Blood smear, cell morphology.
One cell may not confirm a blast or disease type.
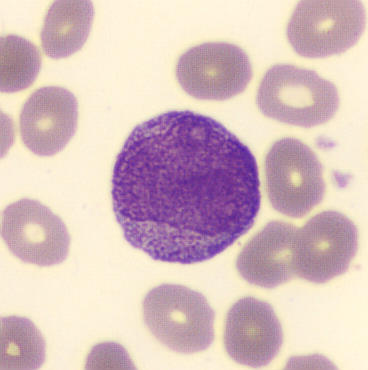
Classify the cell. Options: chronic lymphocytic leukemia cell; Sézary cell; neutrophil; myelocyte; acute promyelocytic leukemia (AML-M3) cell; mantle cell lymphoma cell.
Acute promyelocytic leukemia (AML-M3) cell.